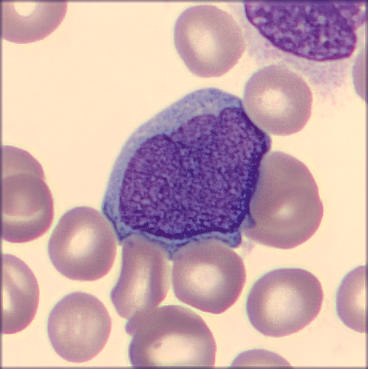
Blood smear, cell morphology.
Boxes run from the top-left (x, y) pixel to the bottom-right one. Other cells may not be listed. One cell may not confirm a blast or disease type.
(101, 86) to (272, 261): monoblast